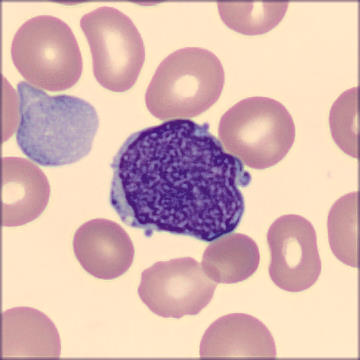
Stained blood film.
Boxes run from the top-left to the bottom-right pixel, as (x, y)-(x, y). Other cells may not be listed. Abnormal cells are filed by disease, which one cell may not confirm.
Undifferentiated blast: (109, 116)-(246, 243)